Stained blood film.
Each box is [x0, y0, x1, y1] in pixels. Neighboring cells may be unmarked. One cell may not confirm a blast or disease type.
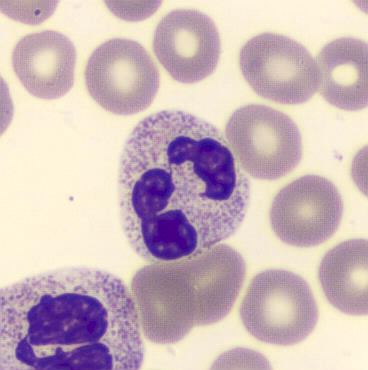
Neutrophil: [114, 105, 249, 264]